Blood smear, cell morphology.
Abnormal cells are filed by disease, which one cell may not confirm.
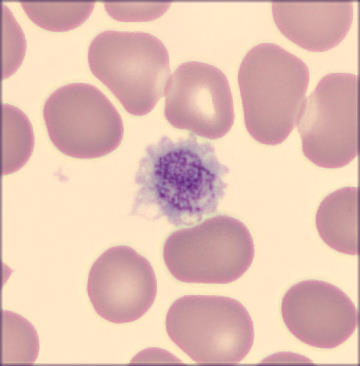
Giant platelet.